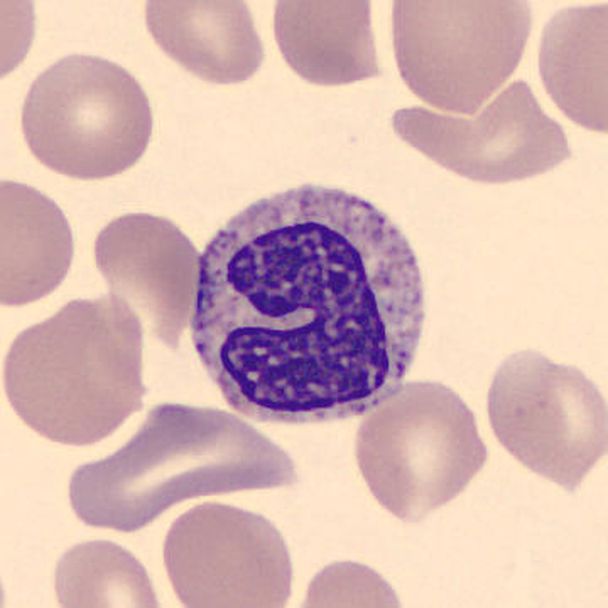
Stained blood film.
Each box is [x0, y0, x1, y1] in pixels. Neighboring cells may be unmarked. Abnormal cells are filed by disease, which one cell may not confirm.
Metamyelocyte: [191, 180, 428, 430]